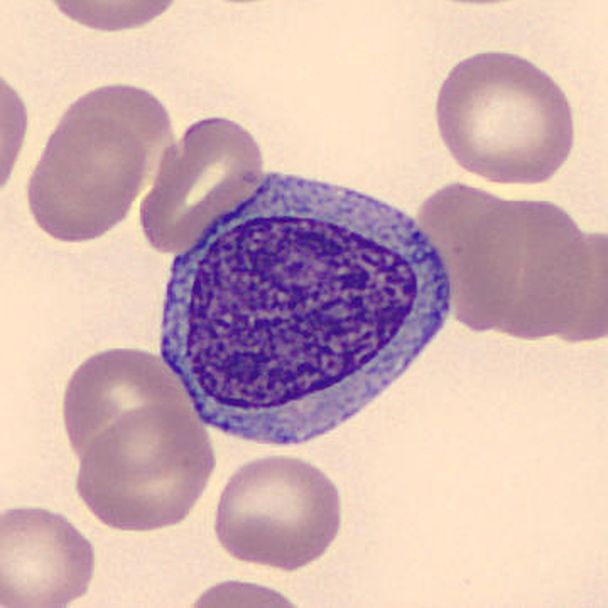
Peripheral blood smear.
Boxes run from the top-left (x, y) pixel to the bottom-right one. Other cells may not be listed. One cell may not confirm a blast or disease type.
(154, 169) to (452, 448): myeloblast